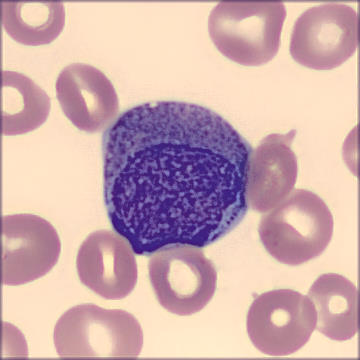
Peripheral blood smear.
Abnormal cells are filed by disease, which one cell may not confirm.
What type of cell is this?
The cell is a myeloblast.